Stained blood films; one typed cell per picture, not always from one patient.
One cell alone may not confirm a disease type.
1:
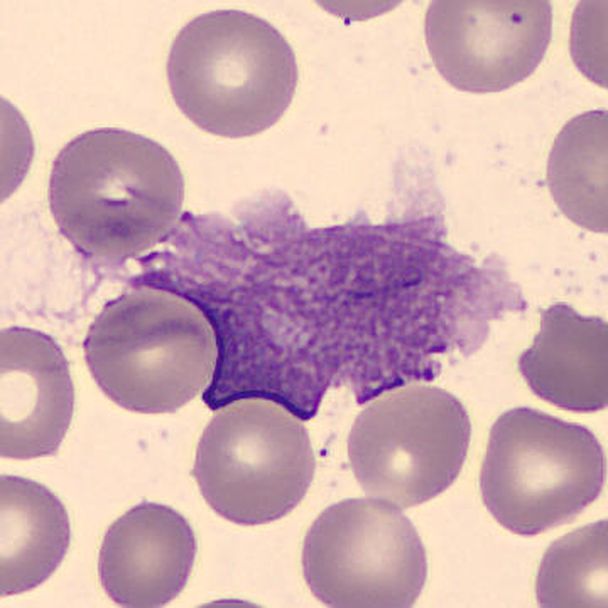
Lysed cell.
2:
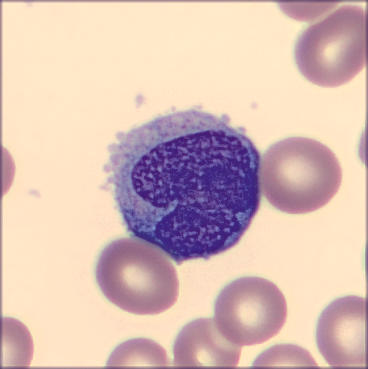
Monocyte.
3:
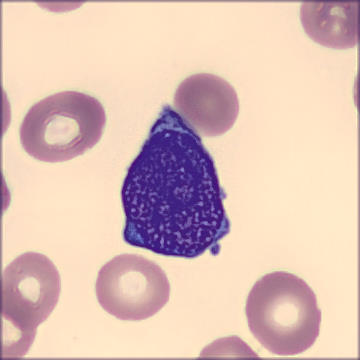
Undifferentiated blast.
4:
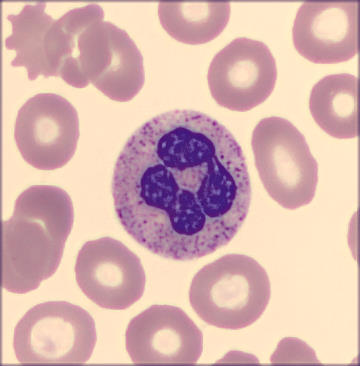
Neutrophil.